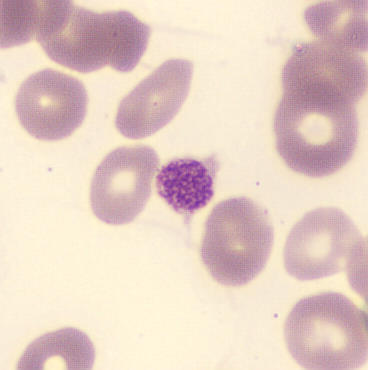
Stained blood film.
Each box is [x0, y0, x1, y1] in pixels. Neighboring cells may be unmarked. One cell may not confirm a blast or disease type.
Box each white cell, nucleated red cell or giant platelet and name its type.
Giant platelet: [151, 154, 204, 219]